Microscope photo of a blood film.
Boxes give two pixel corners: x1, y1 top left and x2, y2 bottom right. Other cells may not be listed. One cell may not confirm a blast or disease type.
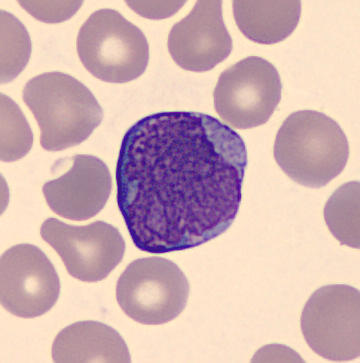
Lymphoblast: x1=113 y1=108 x2=250 y2=255